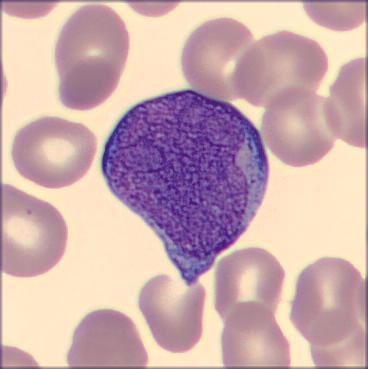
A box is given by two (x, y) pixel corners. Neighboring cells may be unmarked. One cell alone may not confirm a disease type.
Microscope photo of a blood film.
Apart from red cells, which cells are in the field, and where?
Myeloblast: (100, 90)-(268, 281)